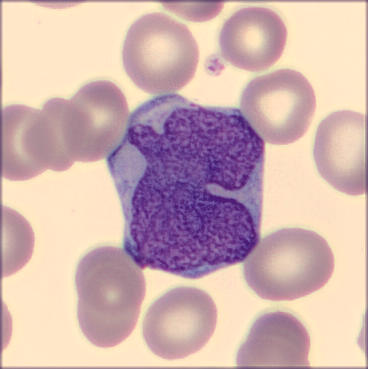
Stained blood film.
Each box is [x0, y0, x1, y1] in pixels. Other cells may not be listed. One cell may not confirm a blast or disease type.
Acute promyelocytic leukemia (AML-M3) cell: [105, 92, 266, 279]